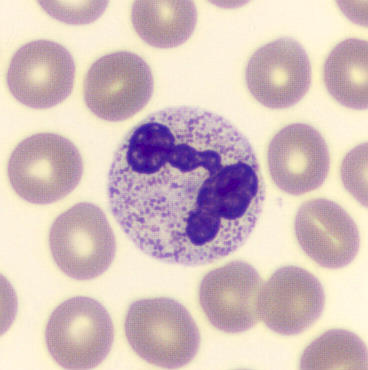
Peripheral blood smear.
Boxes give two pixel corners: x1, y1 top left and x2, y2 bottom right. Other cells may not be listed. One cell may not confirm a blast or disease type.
Neutrophil: x1=104 y1=104 x2=267 y2=269